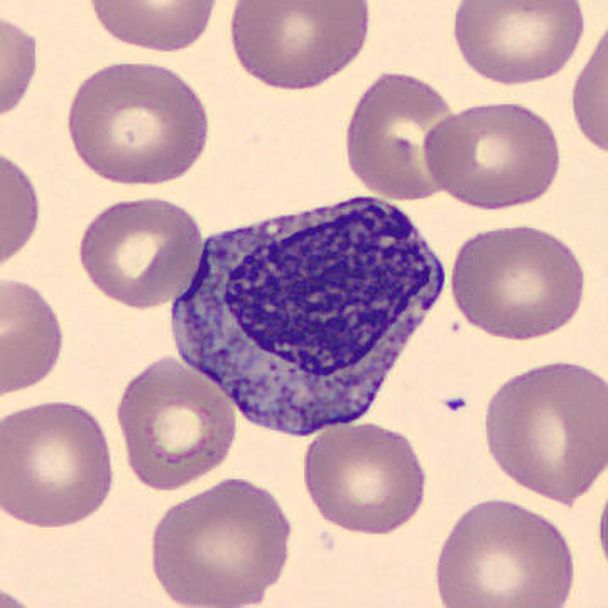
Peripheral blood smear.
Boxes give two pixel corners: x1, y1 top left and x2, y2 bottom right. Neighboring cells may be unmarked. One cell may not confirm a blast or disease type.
Myelocyte: x1=169 y1=193 x2=445 y2=439